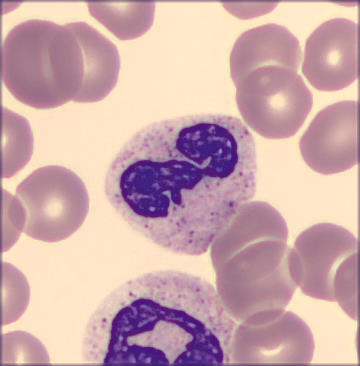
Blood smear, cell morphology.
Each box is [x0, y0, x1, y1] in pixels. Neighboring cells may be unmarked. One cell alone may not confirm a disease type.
Neutrophil: [103, 113, 258, 258]